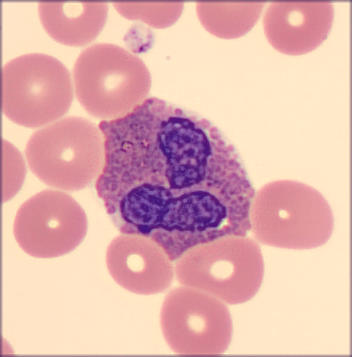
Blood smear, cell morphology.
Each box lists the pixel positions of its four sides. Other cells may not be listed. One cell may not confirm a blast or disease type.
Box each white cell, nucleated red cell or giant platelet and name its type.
Eosinophil: left=95, top=95, right=253, bottom=261